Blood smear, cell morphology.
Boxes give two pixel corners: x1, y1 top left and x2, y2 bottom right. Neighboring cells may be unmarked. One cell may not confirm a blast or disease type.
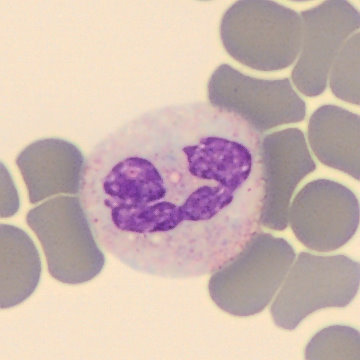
Neutrophil: x1=82 y1=96 x2=268 y2=284